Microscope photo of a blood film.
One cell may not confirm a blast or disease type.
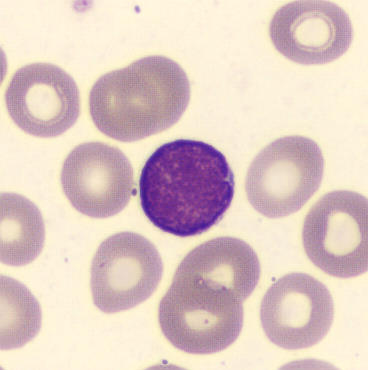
The cell is a mantle cell lymphoma cell.